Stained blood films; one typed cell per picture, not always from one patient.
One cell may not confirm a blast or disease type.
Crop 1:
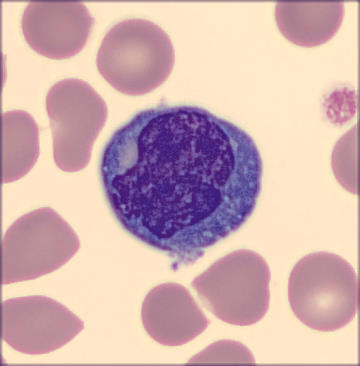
Hyperbasophilic/activated lymphocyte.
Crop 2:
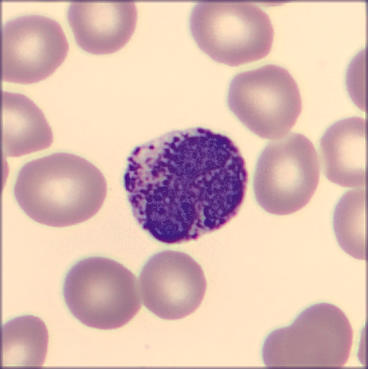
Basophil.
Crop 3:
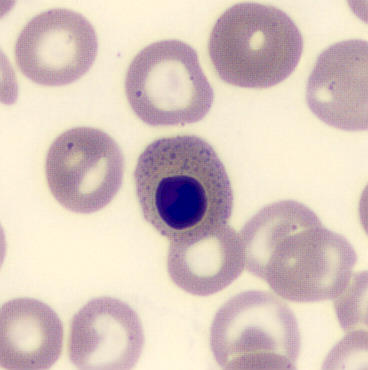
Erythroblast.
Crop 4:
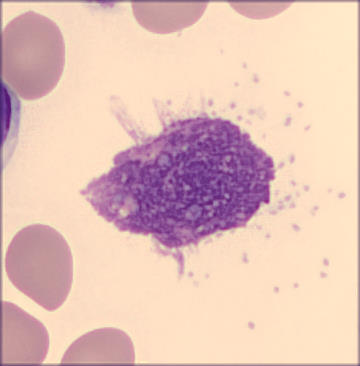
Lysed cell.
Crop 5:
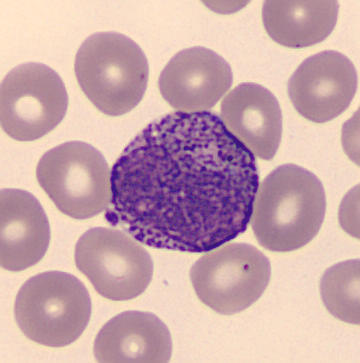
Promyelocyte.
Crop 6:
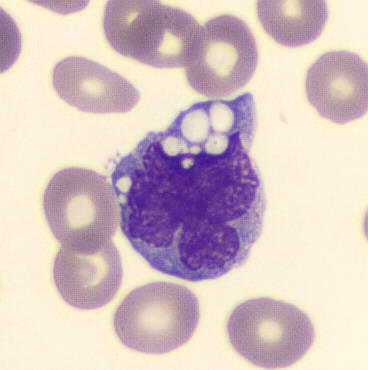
Monocyte.